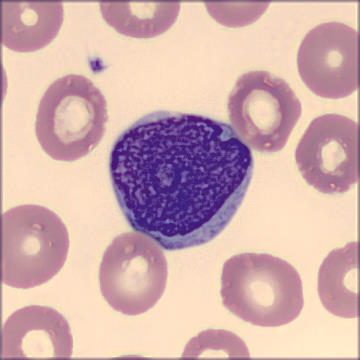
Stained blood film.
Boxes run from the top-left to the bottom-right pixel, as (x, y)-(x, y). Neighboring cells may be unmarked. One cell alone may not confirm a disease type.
(107, 106)-(255, 250): undifferentiated blast